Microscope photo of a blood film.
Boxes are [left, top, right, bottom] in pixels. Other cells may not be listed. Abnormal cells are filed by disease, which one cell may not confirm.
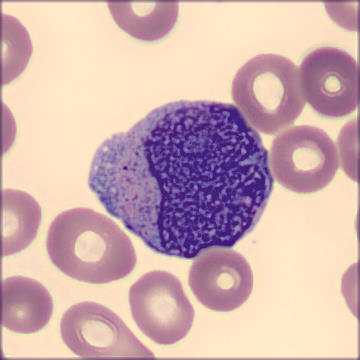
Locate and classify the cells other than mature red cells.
Acute promyelocytic leukemia (AML-M3) cell: [88, 96, 276, 261]